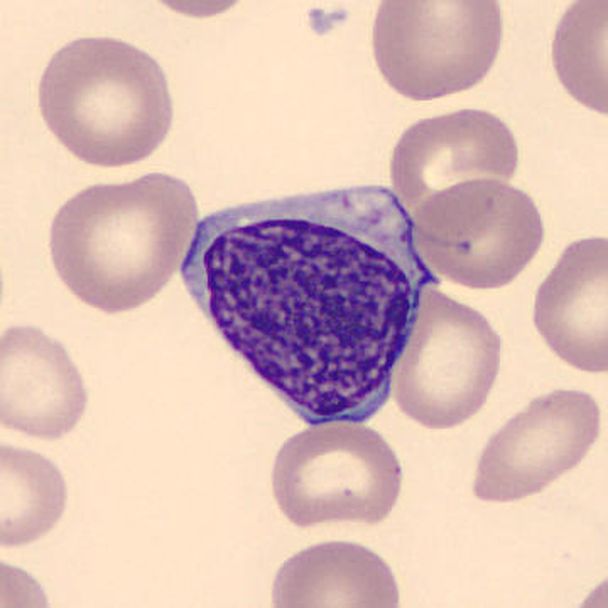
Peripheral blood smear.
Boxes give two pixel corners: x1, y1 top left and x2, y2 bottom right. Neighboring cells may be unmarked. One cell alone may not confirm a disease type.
x1=180 y1=178 x2=432 y2=426: myeloblast